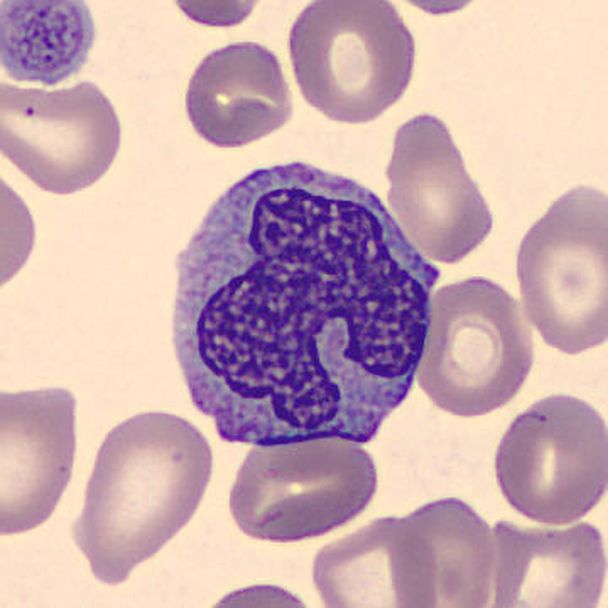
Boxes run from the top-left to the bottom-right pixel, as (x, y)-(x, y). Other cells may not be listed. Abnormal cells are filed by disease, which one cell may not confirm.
Blood smear, cell morphology.
Monocyte: (167, 159)-(438, 453)